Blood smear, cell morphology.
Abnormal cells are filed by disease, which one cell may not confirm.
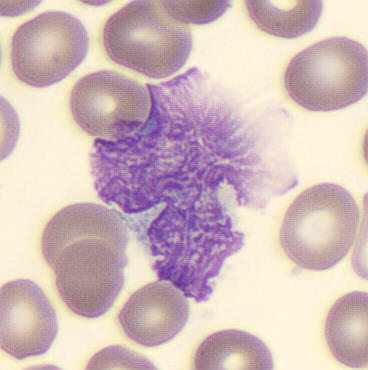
Lysed cell.